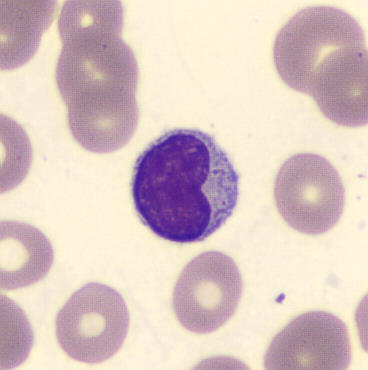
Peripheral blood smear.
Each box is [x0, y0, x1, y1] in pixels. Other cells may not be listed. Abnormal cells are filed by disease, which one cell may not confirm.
[130, 125, 241, 245]: lymphocyte